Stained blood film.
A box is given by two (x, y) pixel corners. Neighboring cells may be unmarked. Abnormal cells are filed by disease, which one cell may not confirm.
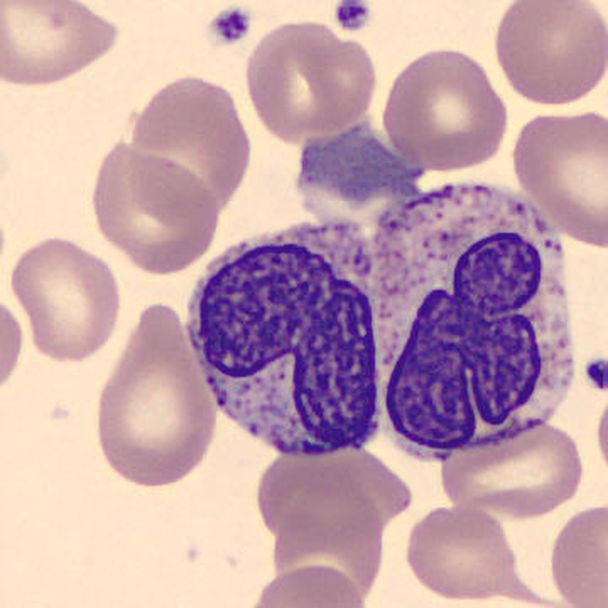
Metamyelocyte: (185, 222)-(382, 459)